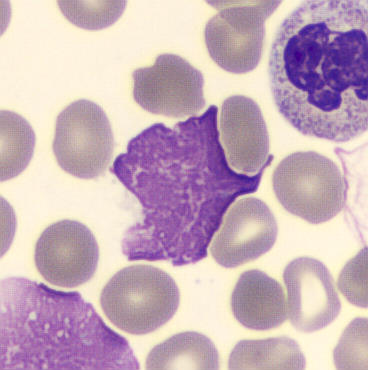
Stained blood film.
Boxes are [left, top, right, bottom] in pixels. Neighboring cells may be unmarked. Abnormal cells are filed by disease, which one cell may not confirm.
Lysed cell: [111, 113, 239, 269]